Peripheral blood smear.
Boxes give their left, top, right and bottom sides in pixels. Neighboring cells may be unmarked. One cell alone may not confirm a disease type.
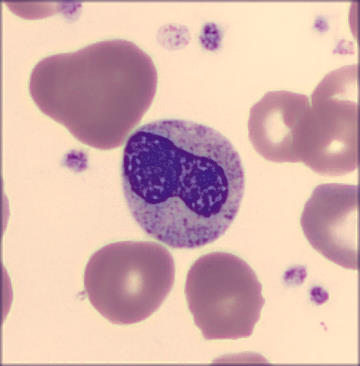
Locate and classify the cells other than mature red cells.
Metamyelocyte: left=119, top=116, right=246, bottom=250